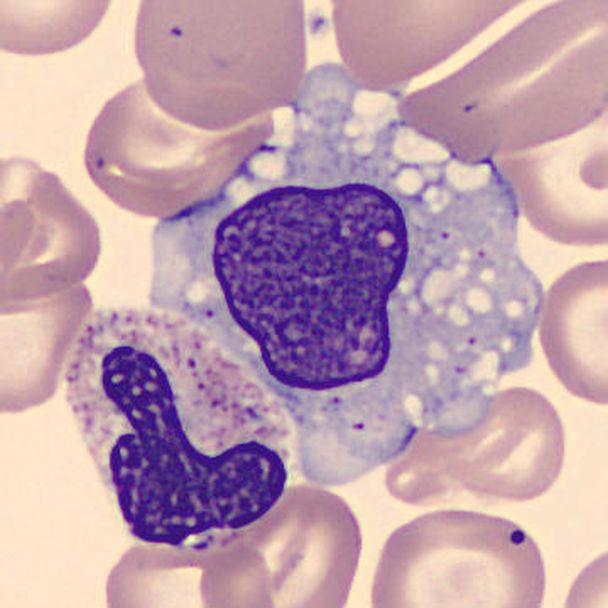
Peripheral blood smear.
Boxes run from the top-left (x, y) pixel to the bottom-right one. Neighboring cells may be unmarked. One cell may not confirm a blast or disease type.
(63, 303) to (274, 552): neutrophil
(153, 58) to (540, 502): monocyte